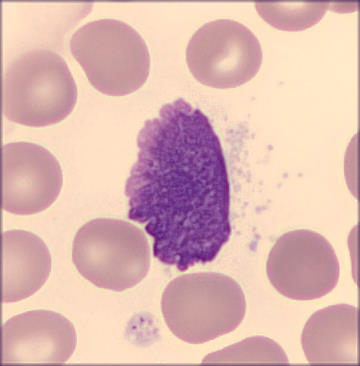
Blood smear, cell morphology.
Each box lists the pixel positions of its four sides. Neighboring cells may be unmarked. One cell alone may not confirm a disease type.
Lysed cell: left=123, top=99, right=232, bottom=272